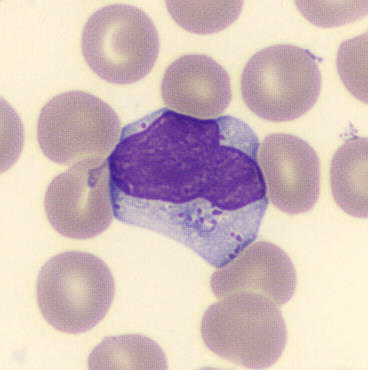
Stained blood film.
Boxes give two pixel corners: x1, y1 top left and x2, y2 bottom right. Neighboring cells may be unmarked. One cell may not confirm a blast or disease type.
Large granular lymphocyte: x1=104 y1=104 x2=271 y2=268